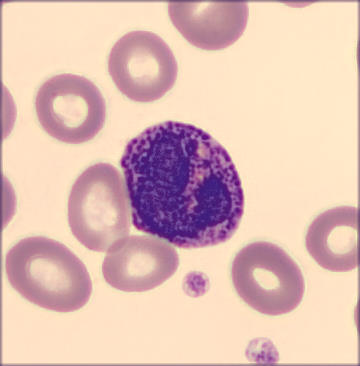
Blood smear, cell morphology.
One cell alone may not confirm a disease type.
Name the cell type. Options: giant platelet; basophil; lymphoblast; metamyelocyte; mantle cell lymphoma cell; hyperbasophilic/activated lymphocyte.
Basophil.